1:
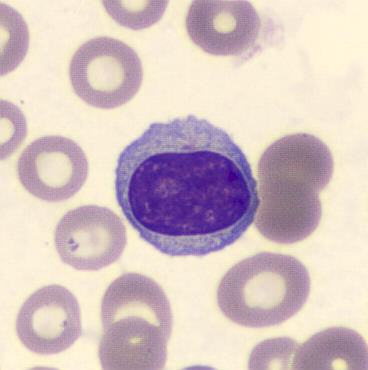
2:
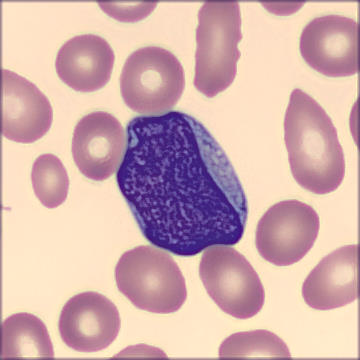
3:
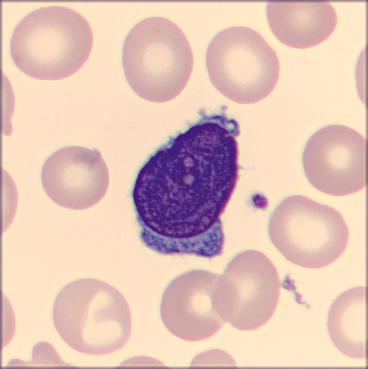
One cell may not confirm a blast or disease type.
Stained blood films; one typed cell per picture, not always from one patient.
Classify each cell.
1: lymphocyte
2: undifferentiated blast
3: Sézary cell